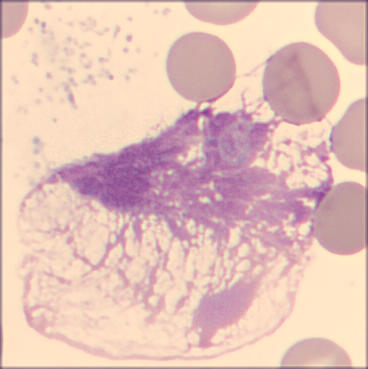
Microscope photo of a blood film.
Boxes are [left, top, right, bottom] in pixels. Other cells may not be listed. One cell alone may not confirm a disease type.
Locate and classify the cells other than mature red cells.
Lysed cell: [14, 95, 330, 360]